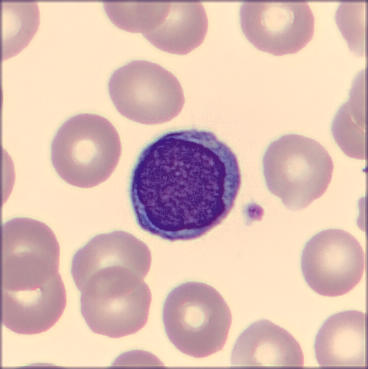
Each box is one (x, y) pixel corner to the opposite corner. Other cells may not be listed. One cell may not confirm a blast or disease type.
Peripheral blood smear.
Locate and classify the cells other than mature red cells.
Lymphoblast: (127, 126) to (241, 240)